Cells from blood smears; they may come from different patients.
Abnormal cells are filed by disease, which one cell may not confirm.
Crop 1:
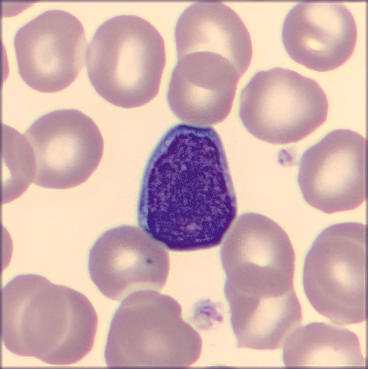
Lymphocyte.
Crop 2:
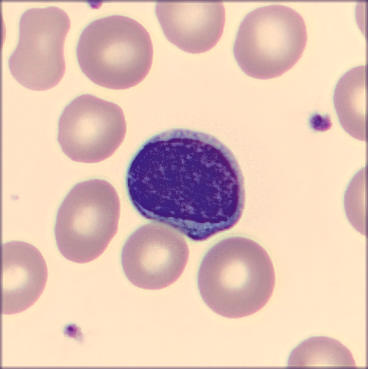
Chronic lymphocytic leukemia cell.
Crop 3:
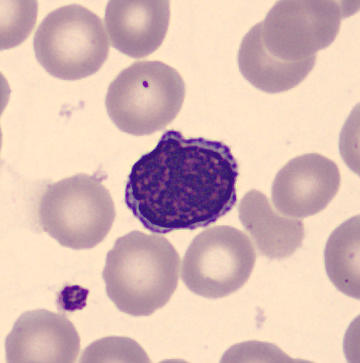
Lymphocyte.